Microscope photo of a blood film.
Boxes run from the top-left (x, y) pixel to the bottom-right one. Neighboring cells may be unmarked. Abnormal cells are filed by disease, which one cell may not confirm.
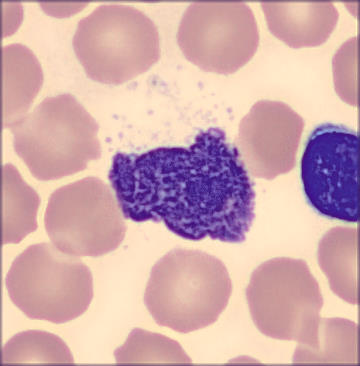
Lysed cell: (107, 124) to (256, 244)